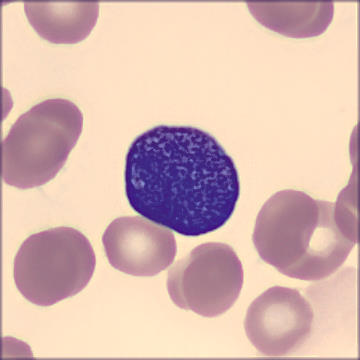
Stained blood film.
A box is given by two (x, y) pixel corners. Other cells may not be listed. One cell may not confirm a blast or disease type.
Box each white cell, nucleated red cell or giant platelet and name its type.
Undifferentiated blast: (123, 121)-(242, 236)